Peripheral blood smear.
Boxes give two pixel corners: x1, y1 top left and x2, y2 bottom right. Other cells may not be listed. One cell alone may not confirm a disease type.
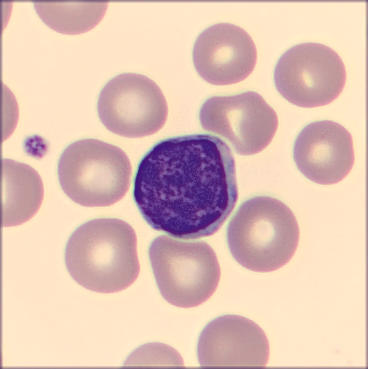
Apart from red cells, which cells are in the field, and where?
Chronic lymphocytic leukemia cell: x1=131 y1=132 x2=238 y2=239